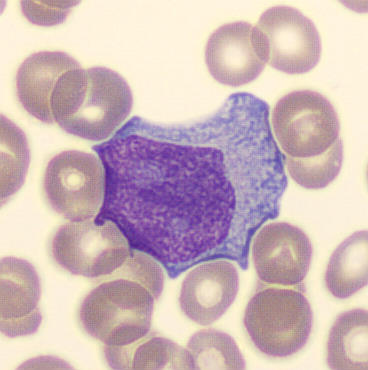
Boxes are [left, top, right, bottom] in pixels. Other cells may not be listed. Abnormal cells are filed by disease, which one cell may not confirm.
Microscope photo of a blood film.
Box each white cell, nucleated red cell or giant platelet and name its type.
Monoblast: [93, 90, 289, 280]